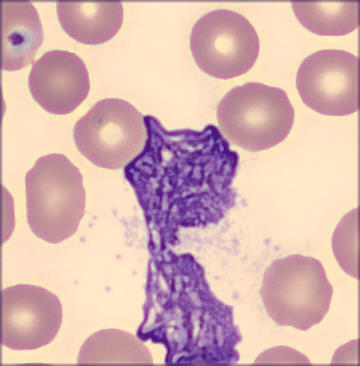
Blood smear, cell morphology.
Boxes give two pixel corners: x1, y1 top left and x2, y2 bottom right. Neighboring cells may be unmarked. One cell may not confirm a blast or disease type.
x1=130 y1=100 x2=256 y2=351: lysed cell